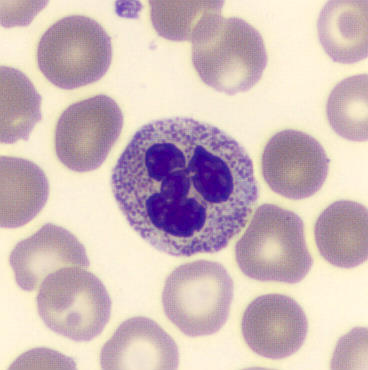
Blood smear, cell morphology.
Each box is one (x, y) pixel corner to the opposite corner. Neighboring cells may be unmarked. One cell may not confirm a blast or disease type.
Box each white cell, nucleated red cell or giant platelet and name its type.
Neutrophil: (108, 114) to (260, 261)